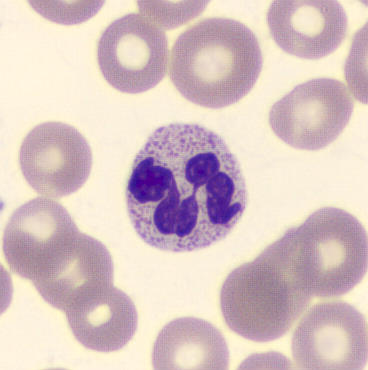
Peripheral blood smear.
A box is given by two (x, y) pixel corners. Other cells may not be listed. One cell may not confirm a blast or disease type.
Neutrophil: (123, 120)-(249, 255)